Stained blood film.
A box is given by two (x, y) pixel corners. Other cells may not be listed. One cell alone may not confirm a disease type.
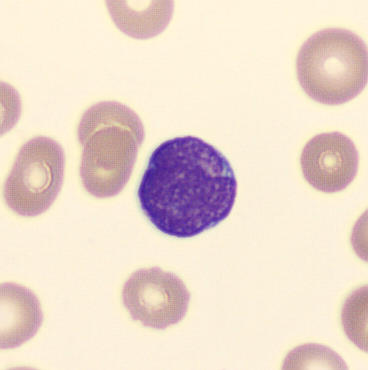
(135, 133)-(240, 241): lymphoblast